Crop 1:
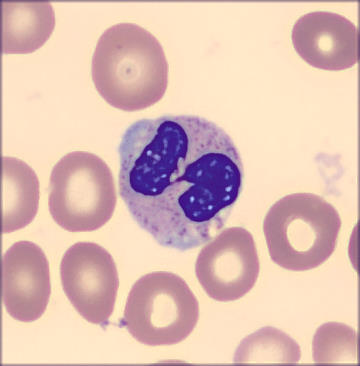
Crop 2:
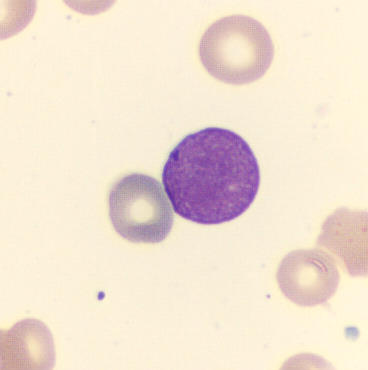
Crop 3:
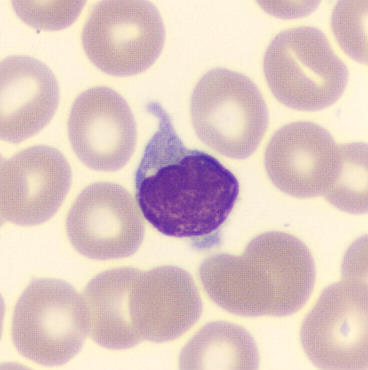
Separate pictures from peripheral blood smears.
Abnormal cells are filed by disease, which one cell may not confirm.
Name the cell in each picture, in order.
Crop 1: neutrophil
Crop 2: lymphoblast
Crop 3: lymphocyte